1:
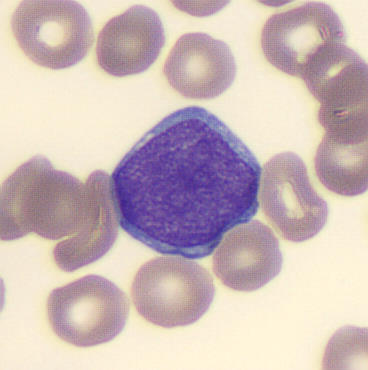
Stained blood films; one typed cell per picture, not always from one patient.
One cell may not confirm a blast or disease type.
Myeloblast.
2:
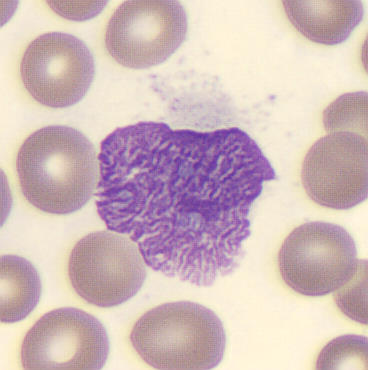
Lysed cell.